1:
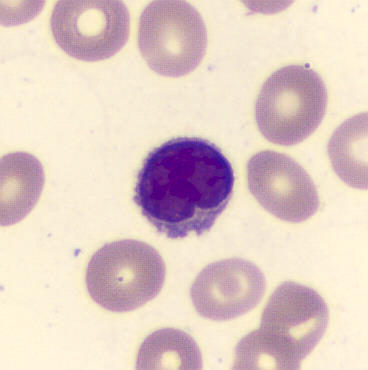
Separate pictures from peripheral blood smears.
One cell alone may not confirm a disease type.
Lymphocyte.
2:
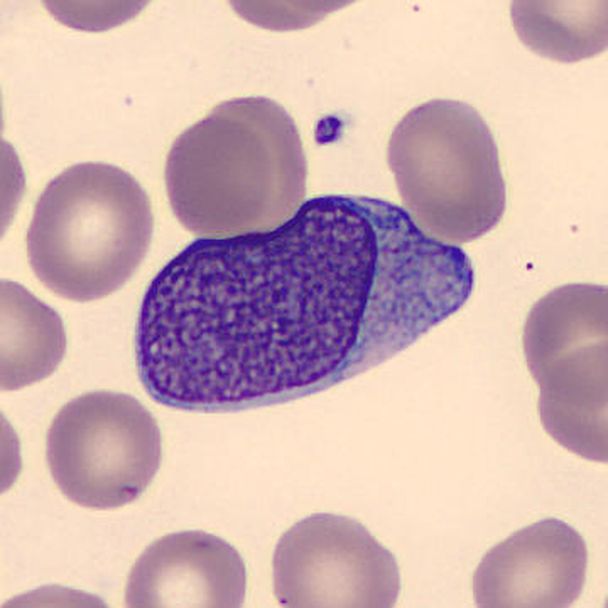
Myeloblast.
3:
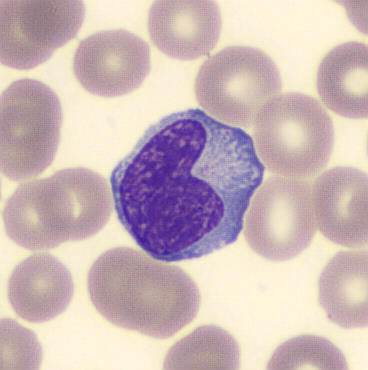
Hyperbasophilic/activated lymphocyte.